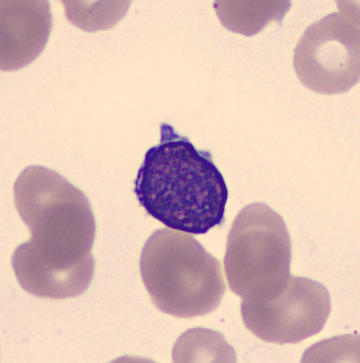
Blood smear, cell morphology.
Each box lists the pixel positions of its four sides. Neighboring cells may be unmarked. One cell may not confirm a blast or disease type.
left=131, top=122, right=228, bottom=235: acute promyelocytic leukemia (AML-M3) cell